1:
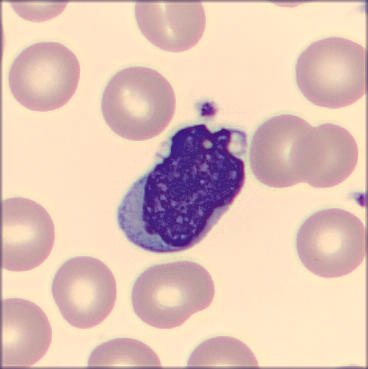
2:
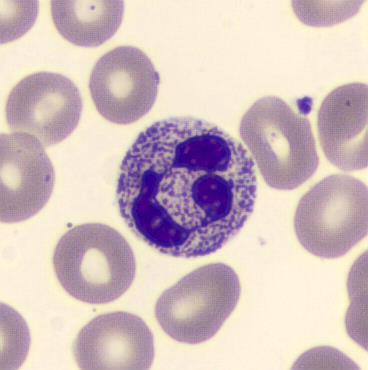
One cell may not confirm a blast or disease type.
Separate pictures from peripheral blood smears.
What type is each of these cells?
1: chronic lymphocytic leukemia cell
2: neutrophil